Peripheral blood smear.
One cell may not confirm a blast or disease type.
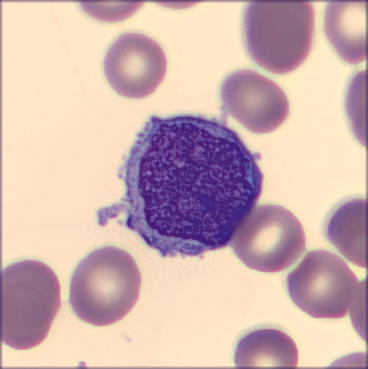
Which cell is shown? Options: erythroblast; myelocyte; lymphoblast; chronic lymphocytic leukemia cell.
Lymphoblast.